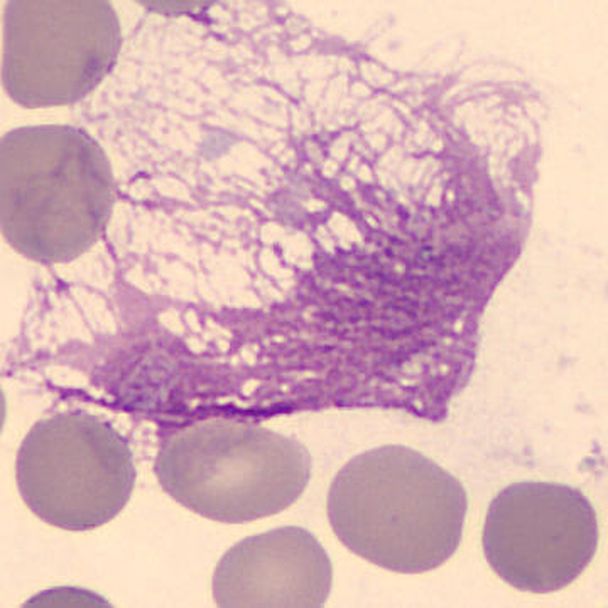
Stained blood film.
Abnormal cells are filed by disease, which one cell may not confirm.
The cell is a lysed cell.